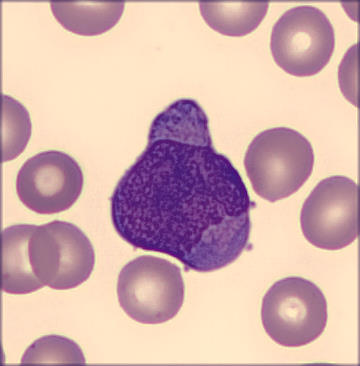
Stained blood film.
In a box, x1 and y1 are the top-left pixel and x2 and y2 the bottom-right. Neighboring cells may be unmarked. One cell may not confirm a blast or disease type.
x1=108 y1=102 x2=253 y2=273: acute promyelocytic leukemia (AML-M3) cell